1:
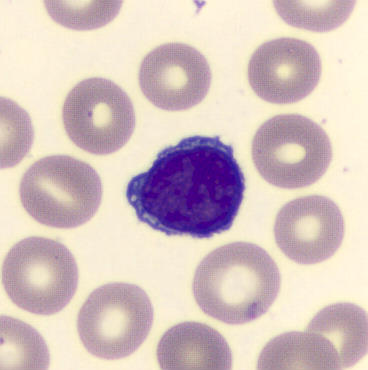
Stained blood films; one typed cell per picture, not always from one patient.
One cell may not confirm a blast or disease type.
Lymphocyte.
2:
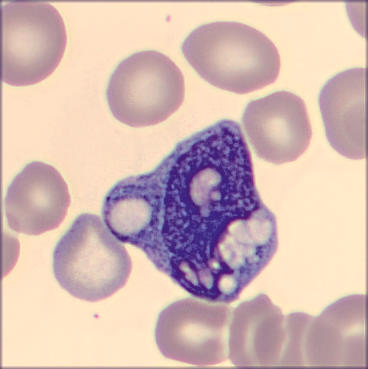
Monocyte.
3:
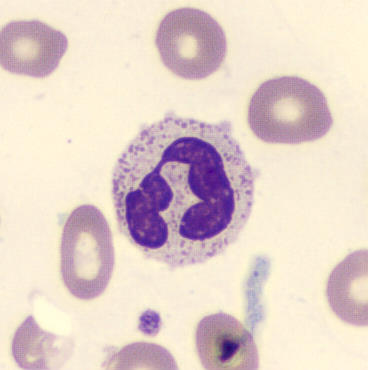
Neutrophil.
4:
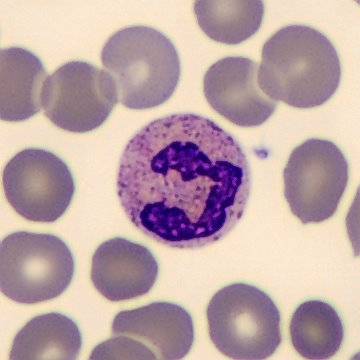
Neutrophil.
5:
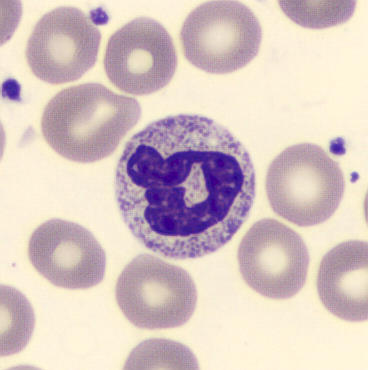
Neutrophil.
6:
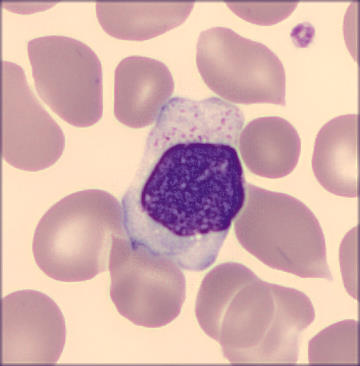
Large granular lymphocyte.